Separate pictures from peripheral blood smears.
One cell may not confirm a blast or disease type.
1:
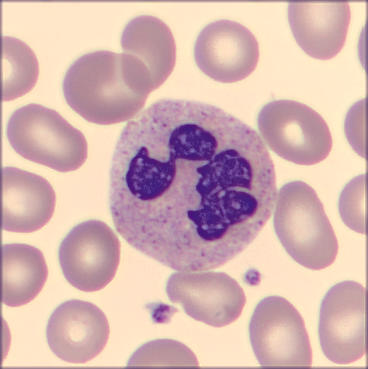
Neutrophil.
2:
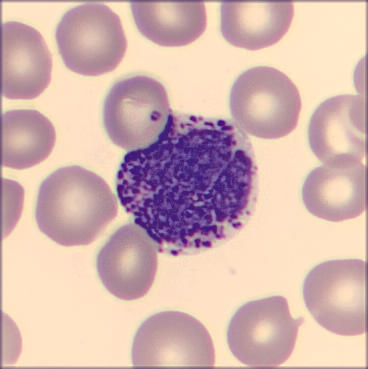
Basophil.
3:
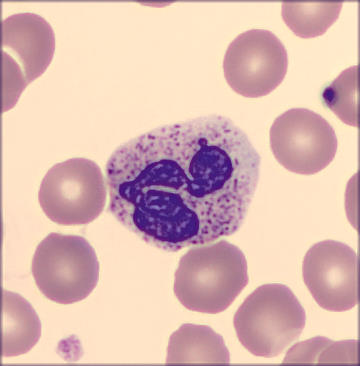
Neutrophil.
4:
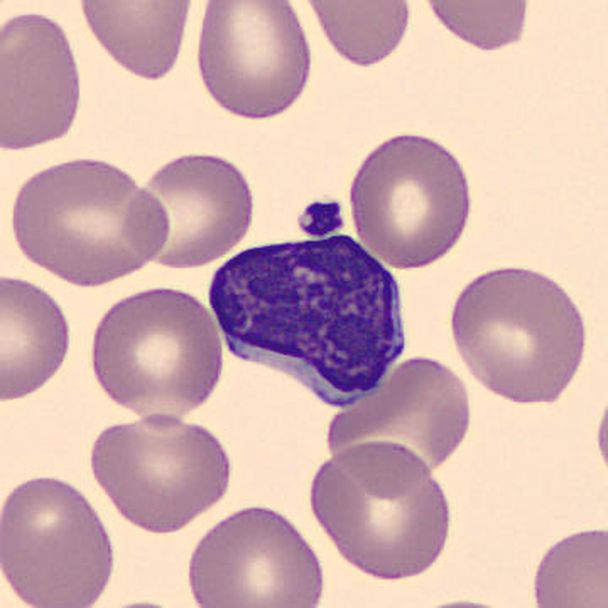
Chronic lymphocytic leukemia cell.